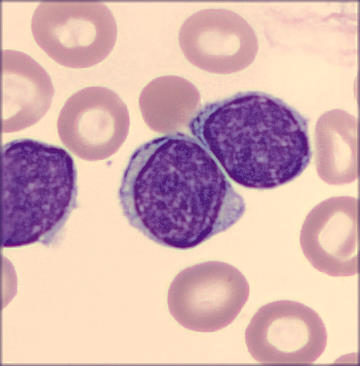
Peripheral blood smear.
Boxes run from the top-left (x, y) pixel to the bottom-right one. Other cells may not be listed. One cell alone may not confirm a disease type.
3 cells are marked: chronic lymphocytic leukemia cell (3).
Chronic lymphocytic leukemia cell: (0, 136) to (79, 249)
Chronic lymphocytic leukemia cell: (117, 132) to (242, 250)
Chronic lymphocytic leukemia cell: (190, 88) to (312, 191)